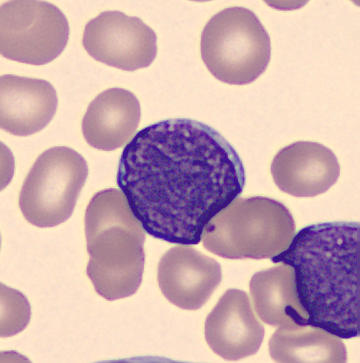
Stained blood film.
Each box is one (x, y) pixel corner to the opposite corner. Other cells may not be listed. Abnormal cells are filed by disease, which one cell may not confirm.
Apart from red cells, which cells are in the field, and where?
Lymphoblast: (116, 114) to (245, 246)
Lymphoblast: (268, 209) to (346, 341)